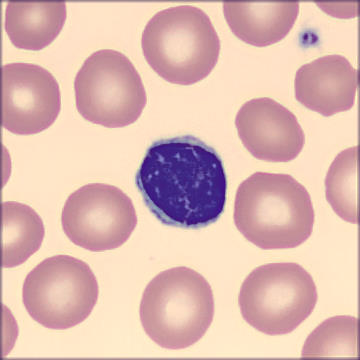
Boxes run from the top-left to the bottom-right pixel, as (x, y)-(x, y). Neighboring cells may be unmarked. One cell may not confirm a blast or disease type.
Stained blood film.
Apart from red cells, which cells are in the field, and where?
Chronic lymphocytic leukemia cell: (135, 132)-(228, 231)